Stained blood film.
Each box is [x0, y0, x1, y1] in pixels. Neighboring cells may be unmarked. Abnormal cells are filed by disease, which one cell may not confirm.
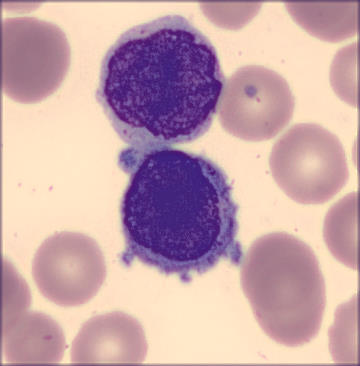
[95, 13, 225, 149]: acute promyelocytic leukemia (AML-M3) cell
[118, 146, 239, 277]: acute promyelocytic leukemia (AML-M3) cell